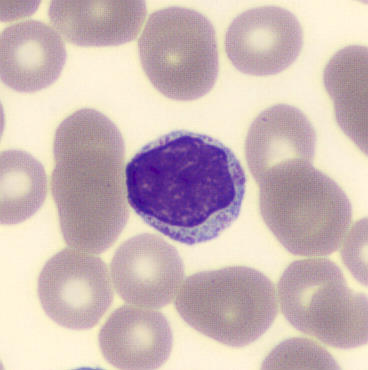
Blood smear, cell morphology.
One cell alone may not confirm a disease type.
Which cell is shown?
Large granular lymphocyte.